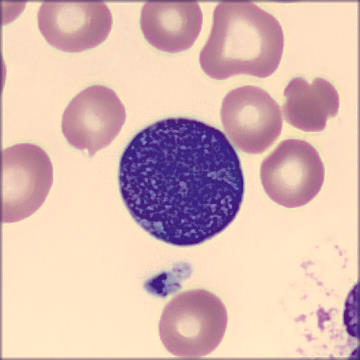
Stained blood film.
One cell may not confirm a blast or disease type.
This is an acute promyelocytic leukemia (AML-M3) cell.